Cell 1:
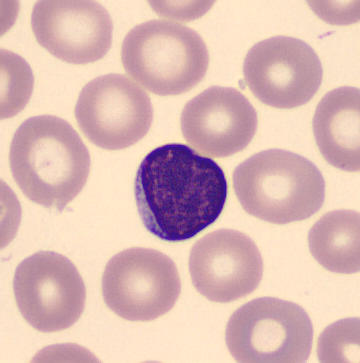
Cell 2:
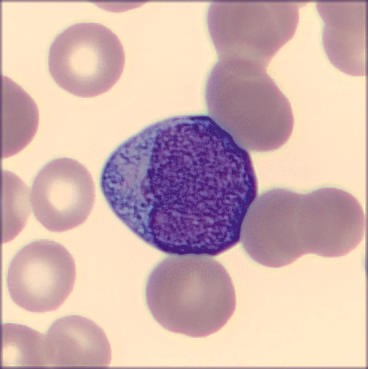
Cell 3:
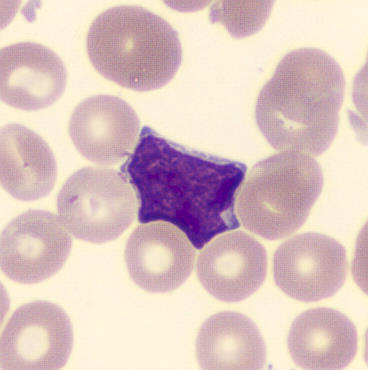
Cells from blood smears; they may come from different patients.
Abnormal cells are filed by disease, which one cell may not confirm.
Cell 1: chronic lymphocytic leukemia cell
Cell 2: myeloblast
Cell 3: follicular lymphoma cell